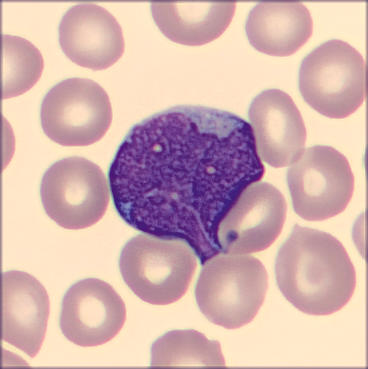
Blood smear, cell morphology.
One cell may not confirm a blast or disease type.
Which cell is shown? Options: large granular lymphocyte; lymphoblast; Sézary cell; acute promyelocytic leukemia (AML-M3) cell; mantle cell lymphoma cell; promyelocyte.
This is a lymphoblast.